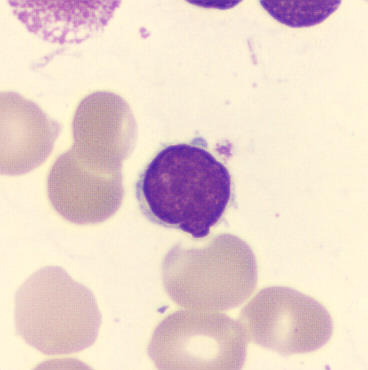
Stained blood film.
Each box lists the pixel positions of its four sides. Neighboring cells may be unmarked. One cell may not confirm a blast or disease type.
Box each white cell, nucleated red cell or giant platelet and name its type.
Follicular lymphoma cell: left=135, top=136, right=234, bottom=239